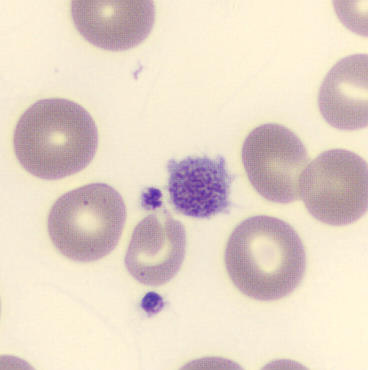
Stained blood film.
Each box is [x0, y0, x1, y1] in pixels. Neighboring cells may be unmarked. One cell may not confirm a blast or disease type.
[159, 140, 244, 219]: giant platelet